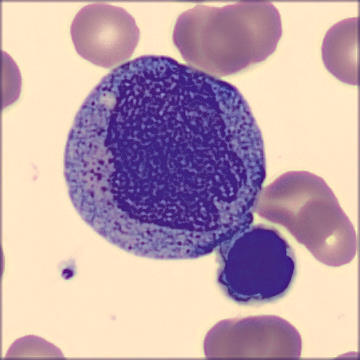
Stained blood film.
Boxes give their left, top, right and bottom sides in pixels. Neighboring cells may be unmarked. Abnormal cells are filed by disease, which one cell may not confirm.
Acute promyelocytic leukemia (AML-M3) cell: left=64, top=51, right=265, bottom=261